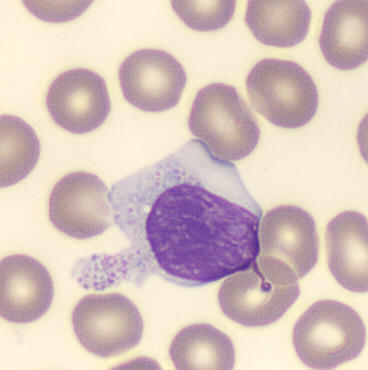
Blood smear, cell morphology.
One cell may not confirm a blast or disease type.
Large granular lymphocyte.